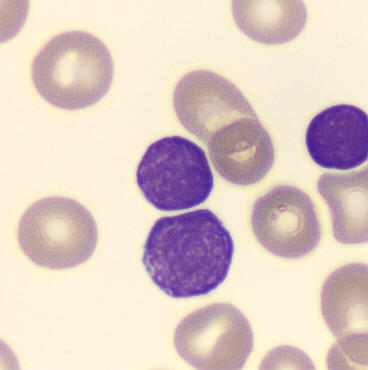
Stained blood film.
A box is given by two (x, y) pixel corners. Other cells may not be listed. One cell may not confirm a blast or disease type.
Follicular lymphoma cell: (133, 135)-(214, 212)
Follicular lymphoma cell: (141, 207)-(236, 298)